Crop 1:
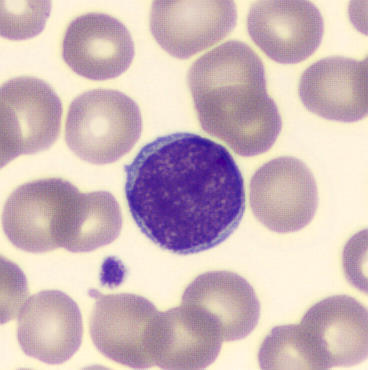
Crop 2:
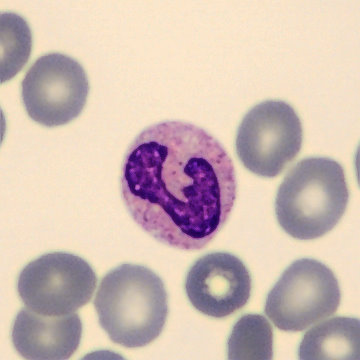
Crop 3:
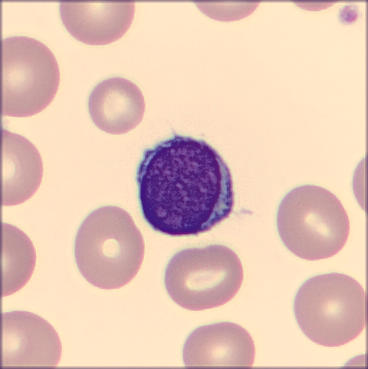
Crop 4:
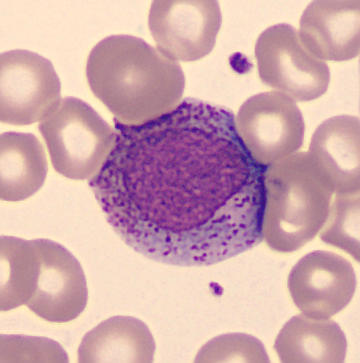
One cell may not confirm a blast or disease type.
Separate pictures from peripheral blood smears.
Crop 1: marginal zone lymphoma cell
Crop 2: neutrophil
Crop 3: lymphocyte
Crop 4: promyelocyte